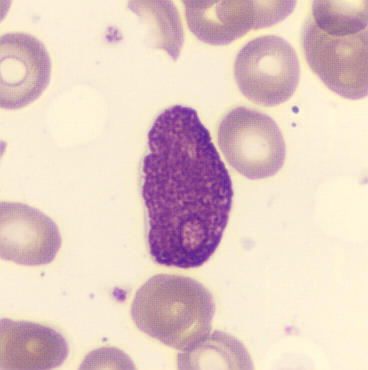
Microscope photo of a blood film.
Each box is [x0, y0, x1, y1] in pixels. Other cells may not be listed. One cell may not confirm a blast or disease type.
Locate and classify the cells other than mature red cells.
Lymphoblast: [133, 102, 235, 272]